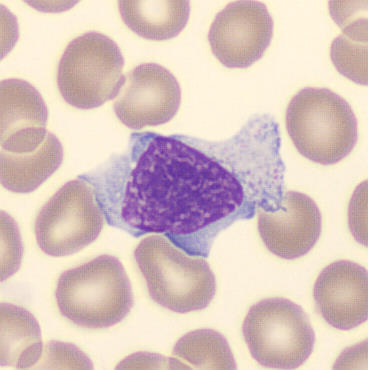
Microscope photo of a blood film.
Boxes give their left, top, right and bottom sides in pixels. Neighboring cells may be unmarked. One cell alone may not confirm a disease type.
left=91, top=123, right=269, bottom=260: hyperbasophilic/activated lymphocyte